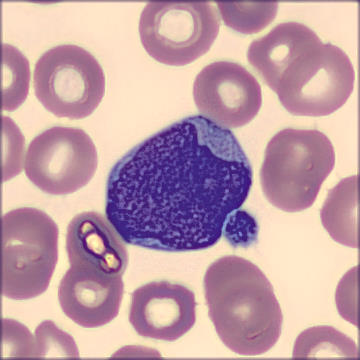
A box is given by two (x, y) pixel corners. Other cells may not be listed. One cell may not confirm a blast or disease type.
Stained blood film.
Myeloblast: (102, 114)-(254, 253)